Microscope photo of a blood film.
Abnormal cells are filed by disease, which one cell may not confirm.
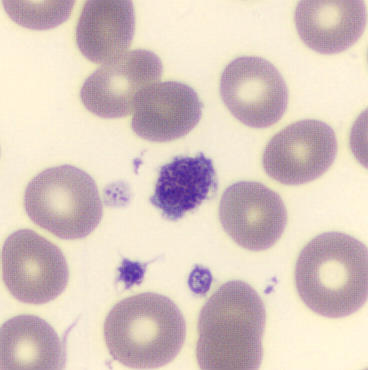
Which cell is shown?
Giant platelet.